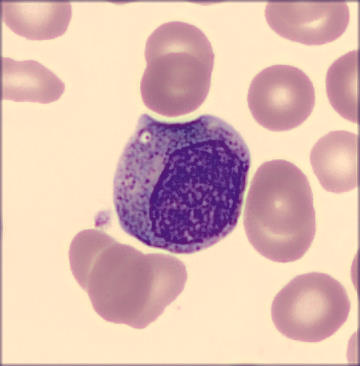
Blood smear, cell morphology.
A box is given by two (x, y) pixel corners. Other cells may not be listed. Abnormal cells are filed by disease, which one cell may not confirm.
(111, 113)-(252, 257): myelocyte